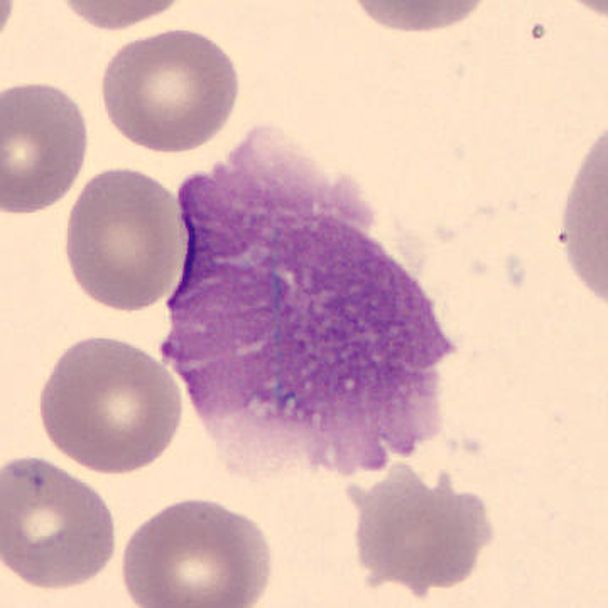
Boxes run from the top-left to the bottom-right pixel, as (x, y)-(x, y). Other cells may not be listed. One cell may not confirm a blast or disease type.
Stained blood film.
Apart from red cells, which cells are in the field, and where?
Lysed cell: (161, 132)-(449, 483)